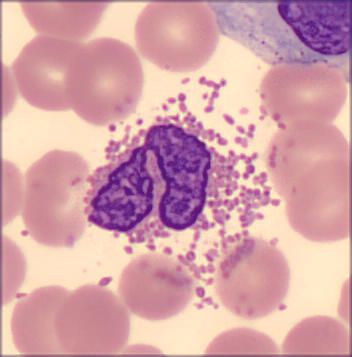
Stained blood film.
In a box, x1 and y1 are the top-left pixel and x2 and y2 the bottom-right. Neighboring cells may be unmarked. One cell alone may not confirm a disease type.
x1=88 y1=118 x2=258 y2=275: eosinophil
x1=200 y1=0 x2=349 y2=68: eosinophil